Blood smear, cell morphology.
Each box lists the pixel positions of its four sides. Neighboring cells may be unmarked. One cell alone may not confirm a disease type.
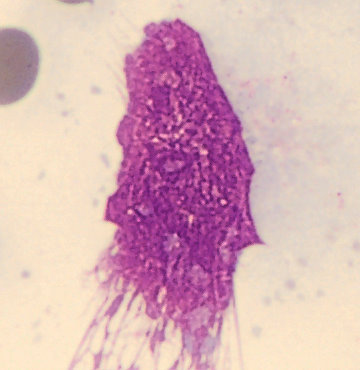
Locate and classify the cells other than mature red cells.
Lysed cell: left=102, top=18, right=261, bottom=363